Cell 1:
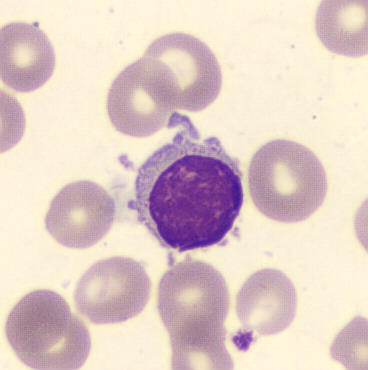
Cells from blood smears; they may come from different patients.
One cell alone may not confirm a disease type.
Lymphocyte.
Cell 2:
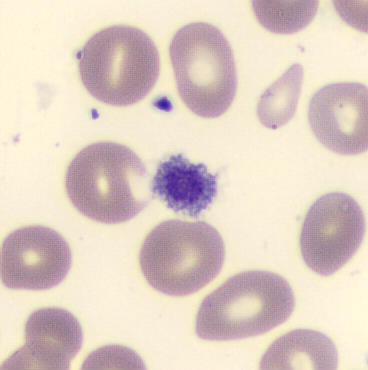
Giant platelet.
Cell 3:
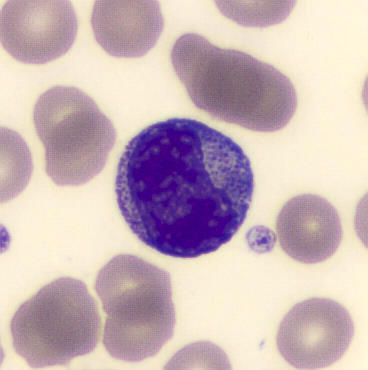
Promyelocyte.